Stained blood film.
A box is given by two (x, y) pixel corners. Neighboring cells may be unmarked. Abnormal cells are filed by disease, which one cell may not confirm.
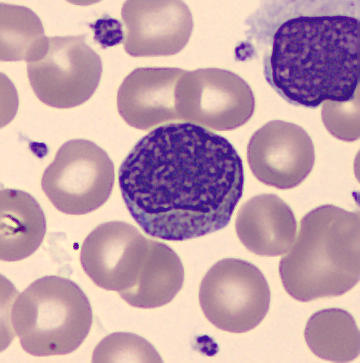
Myelocyte: (118, 121)-(246, 242)
Lymphocyte: (240, 0)-(354, 102)